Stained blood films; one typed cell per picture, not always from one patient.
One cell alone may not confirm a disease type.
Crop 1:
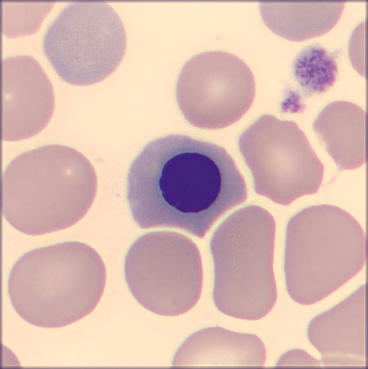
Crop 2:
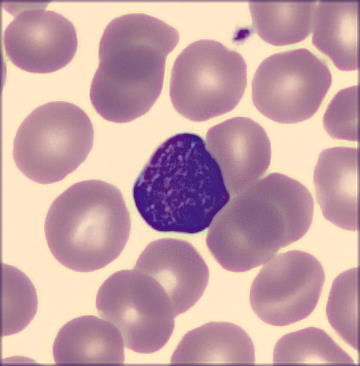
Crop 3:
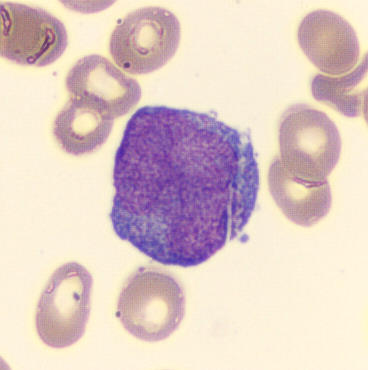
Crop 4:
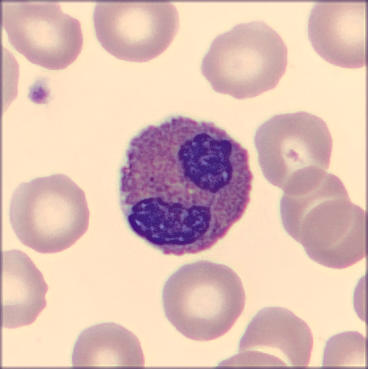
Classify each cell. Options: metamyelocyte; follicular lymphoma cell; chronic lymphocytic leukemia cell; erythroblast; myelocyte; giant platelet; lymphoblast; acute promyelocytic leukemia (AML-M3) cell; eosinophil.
Crop 1: erythroblast
Crop 2: follicular lymphoma cell
Crop 3: acute promyelocytic leukemia (AML-M3) cell
Crop 4: eosinophil